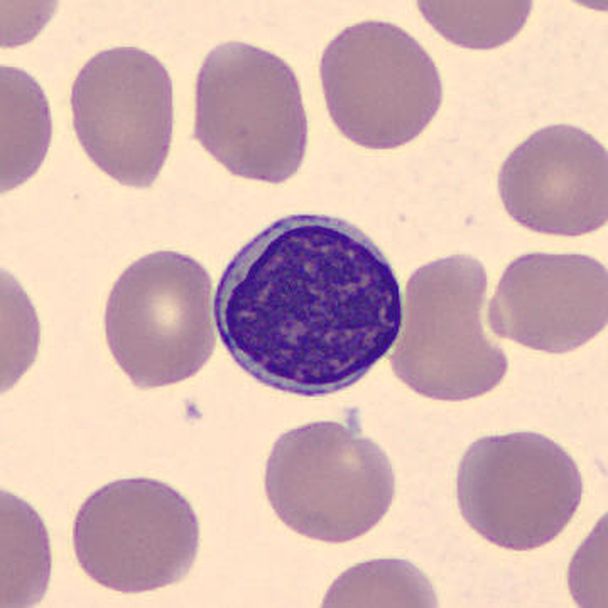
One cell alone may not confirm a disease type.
Stained blood film.
The cell is a lymphocyte.